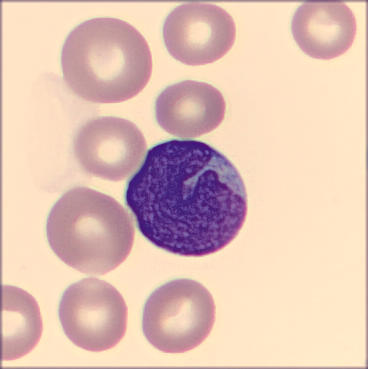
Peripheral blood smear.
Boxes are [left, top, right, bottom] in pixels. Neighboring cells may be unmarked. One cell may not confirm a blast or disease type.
Lymphoblast: [125, 136, 248, 258]